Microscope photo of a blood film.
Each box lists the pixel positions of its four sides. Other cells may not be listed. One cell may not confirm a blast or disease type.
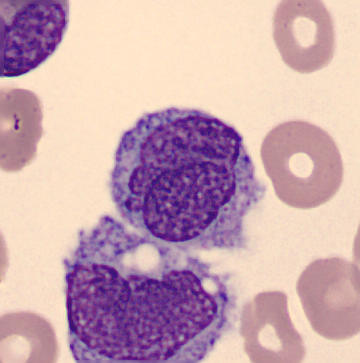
Monoblast: left=61, top=213, right=238, bottom=363
Monoblast: left=106, top=103, right=261, bottom=252